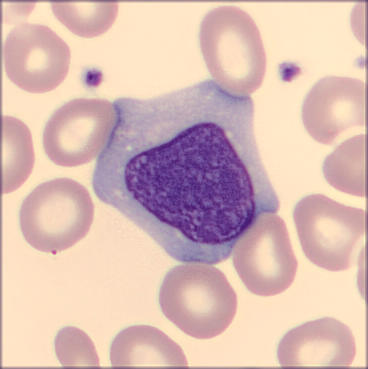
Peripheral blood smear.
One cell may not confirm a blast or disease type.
The cell is a hyperbasophilic/activated lymphocyte.